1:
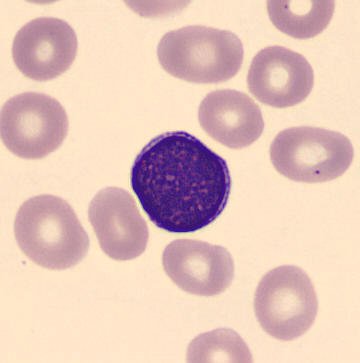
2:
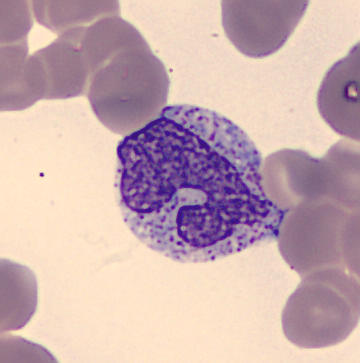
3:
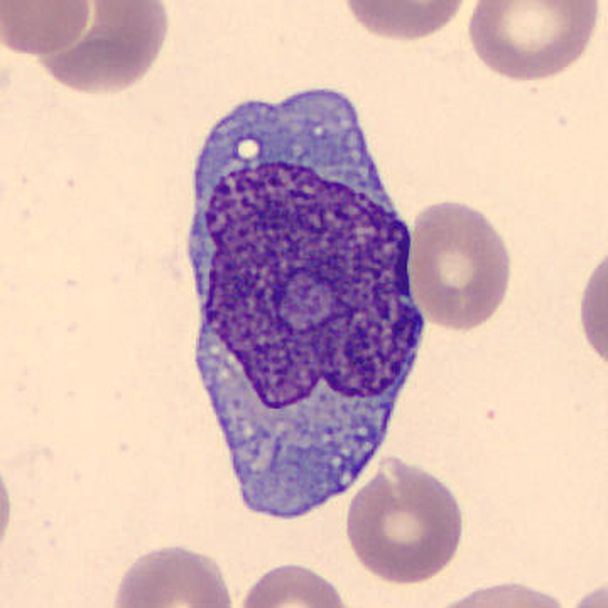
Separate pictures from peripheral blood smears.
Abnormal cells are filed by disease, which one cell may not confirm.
1: lymphocyte
2: metamyelocyte
3: monoblast